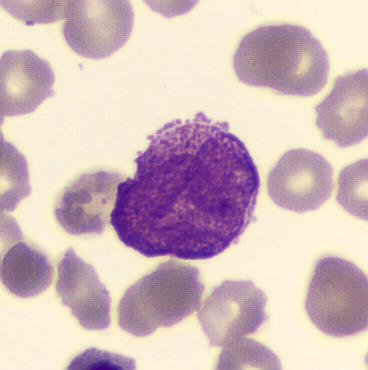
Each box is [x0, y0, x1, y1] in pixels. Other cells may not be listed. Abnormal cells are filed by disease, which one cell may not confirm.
Stained blood film.
Acute promyelocytic leukemia (AML-M3) cell: [112, 112, 262, 263]